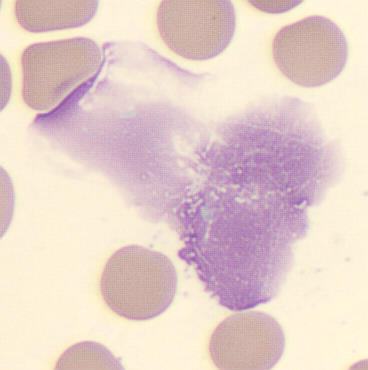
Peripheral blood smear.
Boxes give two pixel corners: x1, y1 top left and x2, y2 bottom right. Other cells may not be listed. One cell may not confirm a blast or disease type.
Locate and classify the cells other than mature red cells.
Lysed cell: x1=168 y1=98 x2=338 y2=313